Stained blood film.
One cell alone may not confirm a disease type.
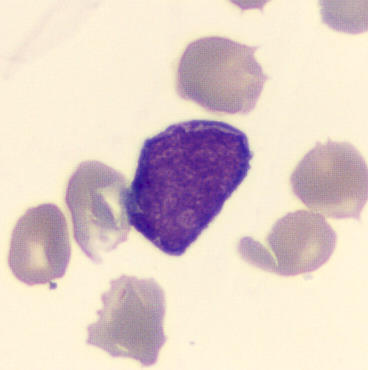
Acute promyelocytic leukemia (AML-M3) cell.